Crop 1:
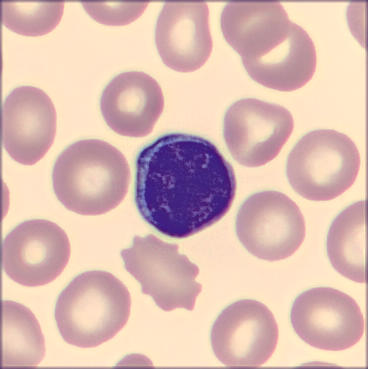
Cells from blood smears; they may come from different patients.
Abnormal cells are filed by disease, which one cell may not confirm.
Chronic lymphocytic leukemia cell.
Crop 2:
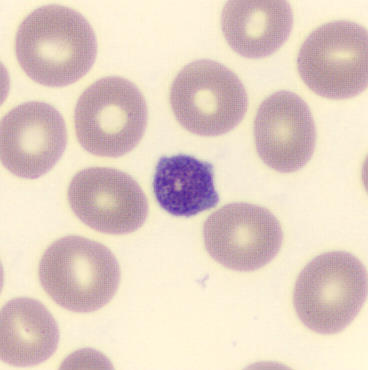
Giant platelet.
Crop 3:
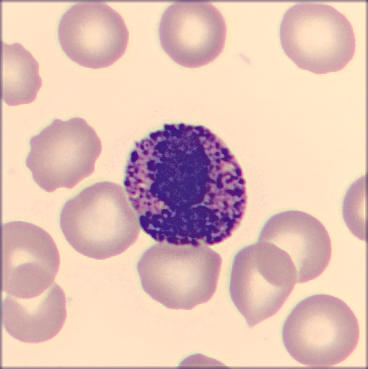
Basophil.
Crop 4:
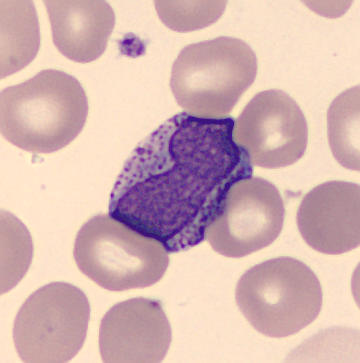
Metamyelocyte.